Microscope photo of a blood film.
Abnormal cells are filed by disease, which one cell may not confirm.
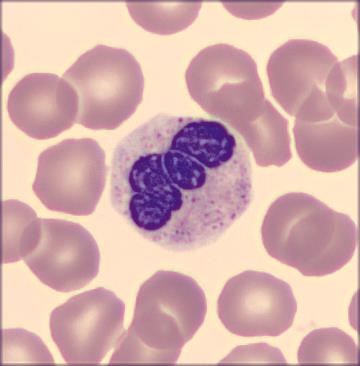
The cell is a neutrophil.